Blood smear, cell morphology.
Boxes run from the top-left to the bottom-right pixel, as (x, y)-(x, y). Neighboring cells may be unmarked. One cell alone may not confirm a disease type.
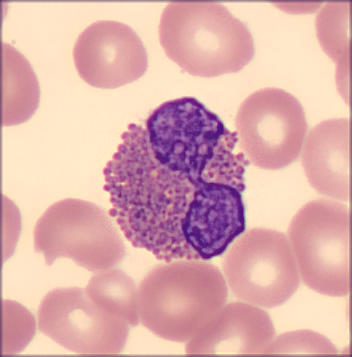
Eosinophil: (100, 97)-(248, 262)